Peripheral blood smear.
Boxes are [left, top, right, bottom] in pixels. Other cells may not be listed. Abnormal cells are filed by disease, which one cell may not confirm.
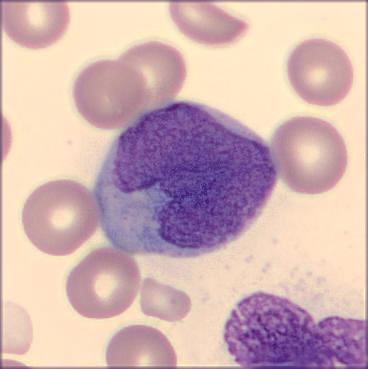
[92, 98, 277, 259]: monoblast